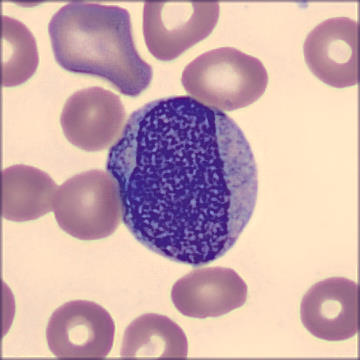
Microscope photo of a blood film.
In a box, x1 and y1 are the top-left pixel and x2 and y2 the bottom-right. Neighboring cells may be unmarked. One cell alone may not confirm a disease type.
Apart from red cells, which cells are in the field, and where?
Acute promyelocytic leukemia (AML-M3) cell: x1=105 y1=95 x2=260 y2=267